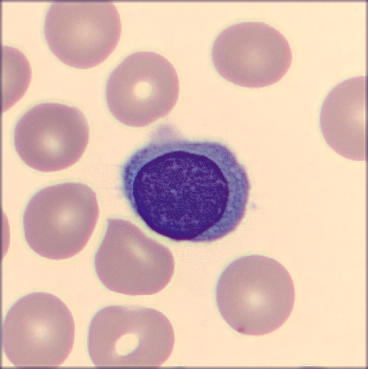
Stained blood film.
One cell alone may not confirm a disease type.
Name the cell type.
Lymphocyte.